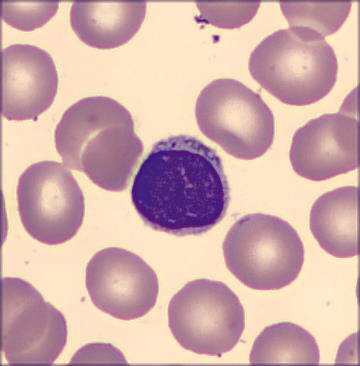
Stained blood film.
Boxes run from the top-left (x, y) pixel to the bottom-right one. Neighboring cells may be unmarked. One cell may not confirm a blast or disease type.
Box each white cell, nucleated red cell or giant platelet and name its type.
Large granular lymphocyte: (130, 133) to (230, 238)